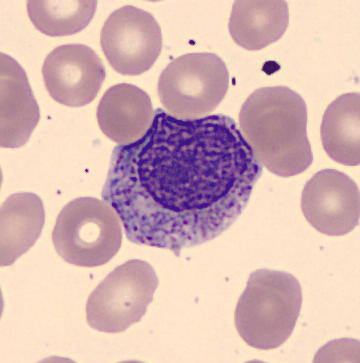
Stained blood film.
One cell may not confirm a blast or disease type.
The cell is a myelocyte.